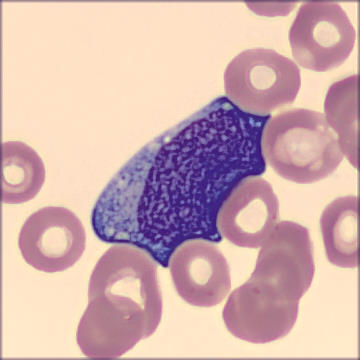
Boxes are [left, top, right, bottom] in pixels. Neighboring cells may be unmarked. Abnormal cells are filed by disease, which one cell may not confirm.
Peripheral blood smear.
[90, 96, 270, 268]: undifferentiated blast